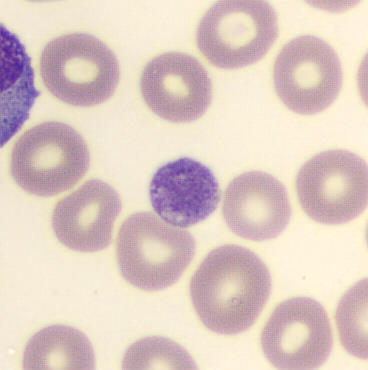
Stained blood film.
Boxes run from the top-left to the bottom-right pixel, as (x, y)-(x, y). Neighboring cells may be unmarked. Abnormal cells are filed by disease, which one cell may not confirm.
(148, 156)-(221, 226): giant platelet